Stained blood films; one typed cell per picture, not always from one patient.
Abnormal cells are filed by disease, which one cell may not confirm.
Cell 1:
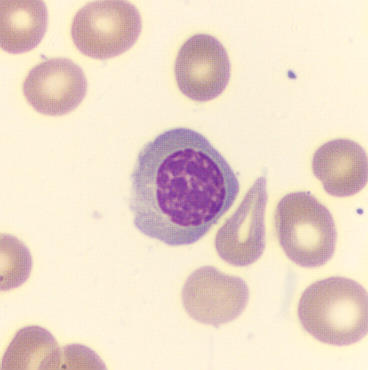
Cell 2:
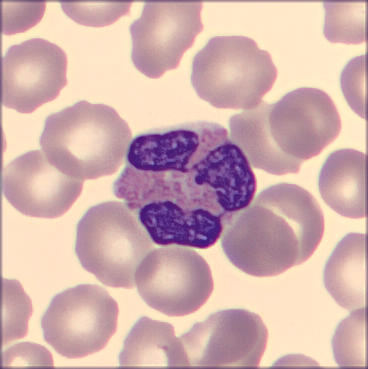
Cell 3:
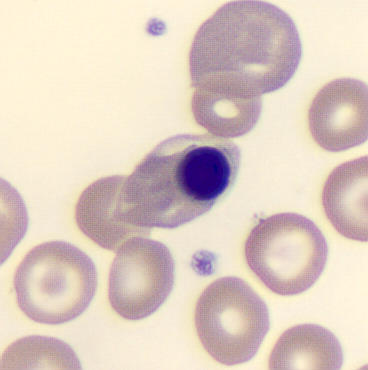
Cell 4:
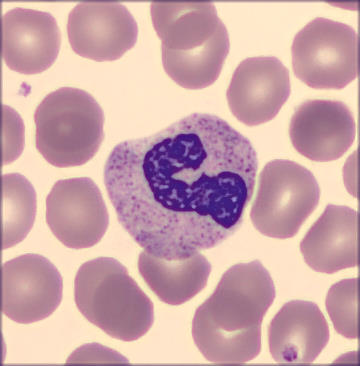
Cell 1: erythroblast
Cell 2: eosinophil
Cell 3: erythroblast
Cell 4: neutrophil